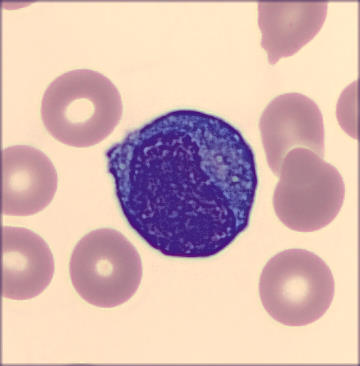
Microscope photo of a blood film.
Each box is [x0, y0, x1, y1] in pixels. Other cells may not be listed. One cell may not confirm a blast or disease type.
Hyperbasophilic/activated lymphocyte: [105, 106, 259, 258]